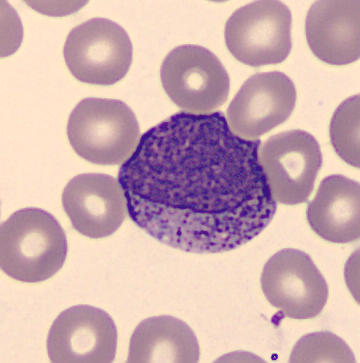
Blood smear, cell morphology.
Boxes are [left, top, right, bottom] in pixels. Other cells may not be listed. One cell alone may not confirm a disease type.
Promyelocyte: [116, 104, 275, 255]